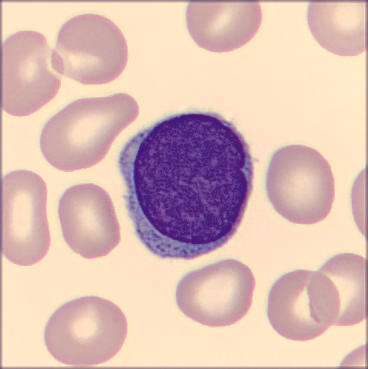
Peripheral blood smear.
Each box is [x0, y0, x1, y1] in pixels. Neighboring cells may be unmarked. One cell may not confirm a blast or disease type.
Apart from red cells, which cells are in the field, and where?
Sézary cell: [118, 108, 256, 262]